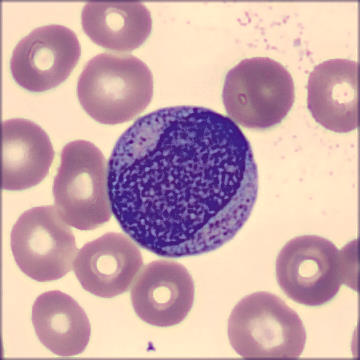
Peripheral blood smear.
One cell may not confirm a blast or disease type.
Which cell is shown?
Acute promyelocytic leukemia (AML-M3) cell.